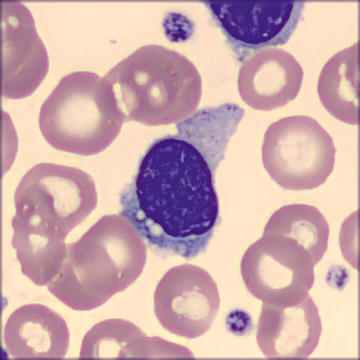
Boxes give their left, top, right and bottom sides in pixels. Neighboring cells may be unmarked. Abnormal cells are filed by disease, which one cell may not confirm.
Blood smear, cell morphology.
Large granular lymphocyte: left=121, top=110, right=239, bottom=261
Large granular lymphocyte: left=202, top=0, right=309, bottom=60